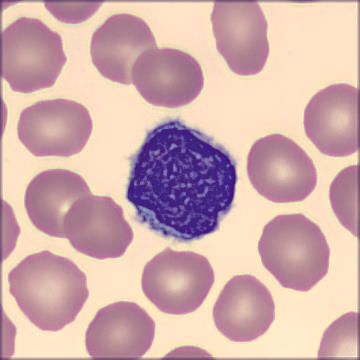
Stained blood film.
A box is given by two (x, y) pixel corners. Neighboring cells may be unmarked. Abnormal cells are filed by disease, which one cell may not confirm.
Chronic lymphocytic leukemia cell: (125, 116)-(239, 243)